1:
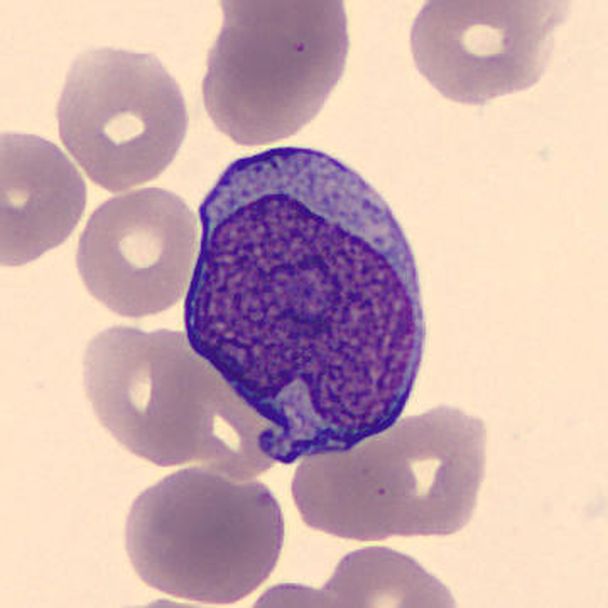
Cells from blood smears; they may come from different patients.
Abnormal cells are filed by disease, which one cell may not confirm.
Myeloblast.
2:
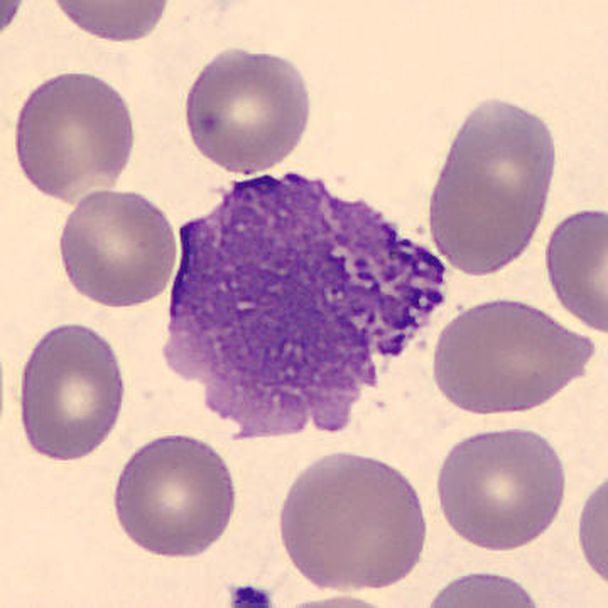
Lysed cell.